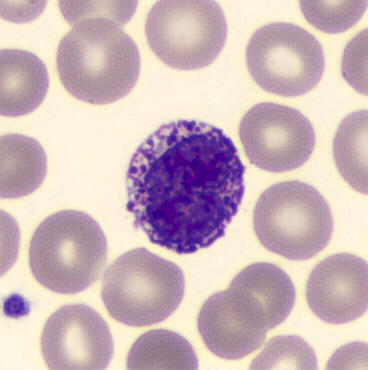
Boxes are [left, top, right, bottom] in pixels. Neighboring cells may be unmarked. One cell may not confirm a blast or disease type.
Microscope photo of a blood film.
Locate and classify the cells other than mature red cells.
Basophil: [123, 117, 248, 257]